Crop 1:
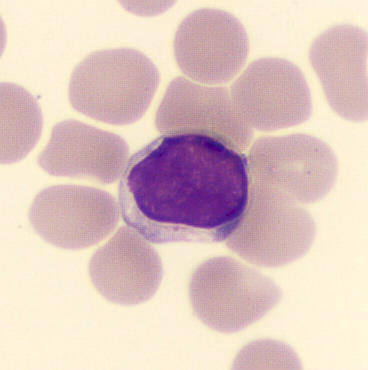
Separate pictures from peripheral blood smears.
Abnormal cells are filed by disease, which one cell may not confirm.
Follicular lymphoma cell.
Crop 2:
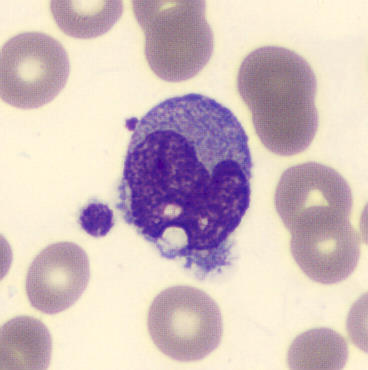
Monocyte.
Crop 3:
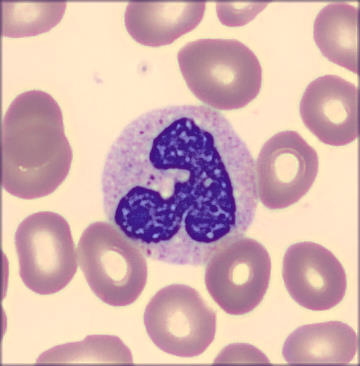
Neutrophil.
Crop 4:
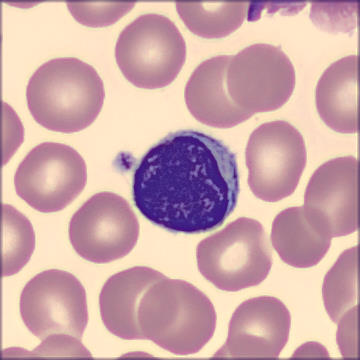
Chronic lymphocytic leukemia cell.